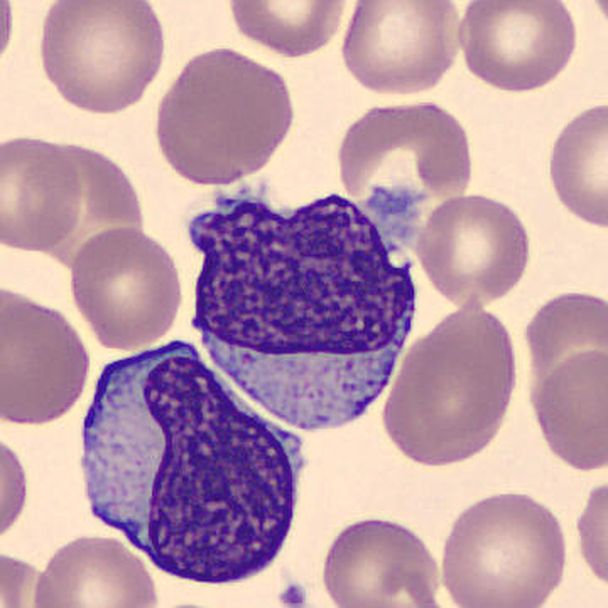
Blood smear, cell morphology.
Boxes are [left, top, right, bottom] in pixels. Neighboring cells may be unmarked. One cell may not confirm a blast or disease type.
[77, 338, 308, 586]: marginal zone lymphoma cell
[185, 187, 420, 433]: marginal zone lymphoma cell